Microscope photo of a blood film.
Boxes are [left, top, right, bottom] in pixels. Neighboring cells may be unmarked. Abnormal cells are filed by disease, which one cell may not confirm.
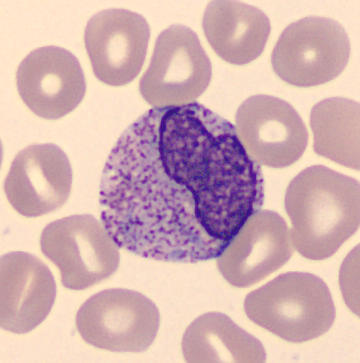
[94, 100, 265, 265]: metamyelocyte